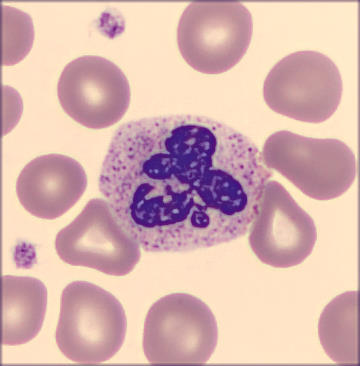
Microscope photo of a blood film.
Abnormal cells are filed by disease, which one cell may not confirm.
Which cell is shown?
Neutrophil.